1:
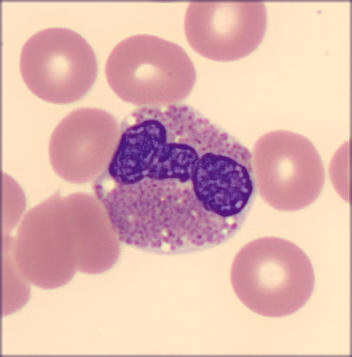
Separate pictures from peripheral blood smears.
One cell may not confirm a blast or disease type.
Eosinophil.
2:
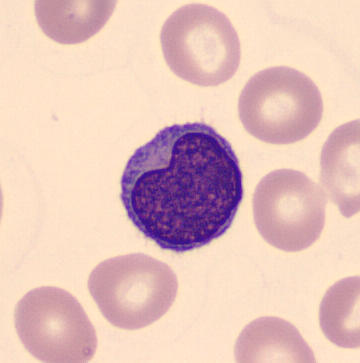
Marginal zone lymphoma cell.